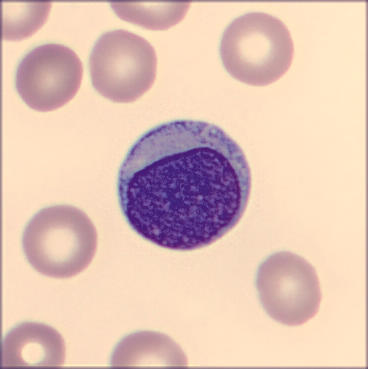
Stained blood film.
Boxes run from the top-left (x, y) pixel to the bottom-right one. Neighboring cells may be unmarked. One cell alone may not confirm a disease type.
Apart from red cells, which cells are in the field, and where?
Lymphocyte: (116, 115) to (251, 253)